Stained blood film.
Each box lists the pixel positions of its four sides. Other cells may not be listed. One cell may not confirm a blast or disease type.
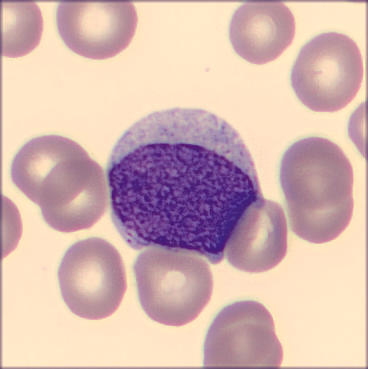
Myeloblast: left=103, top=107, right=261, bottom=265